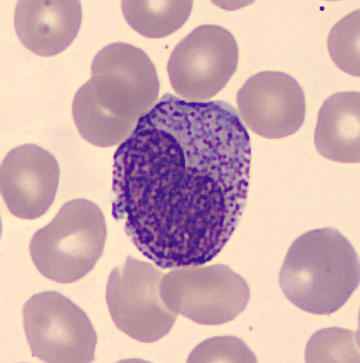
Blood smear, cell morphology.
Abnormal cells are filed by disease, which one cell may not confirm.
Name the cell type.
Myelocyte.